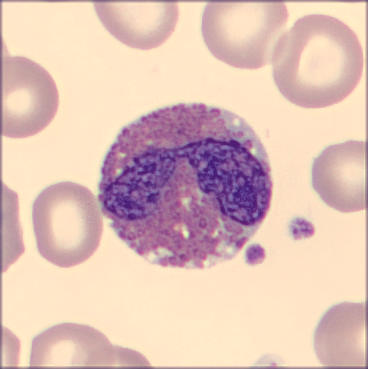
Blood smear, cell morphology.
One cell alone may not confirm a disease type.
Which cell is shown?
Eosinophil.